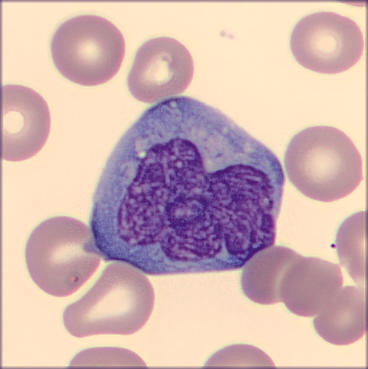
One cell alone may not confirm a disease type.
Microscope photo of a blood film.
The cell is a hyperbasophilic/activated lymphocyte.